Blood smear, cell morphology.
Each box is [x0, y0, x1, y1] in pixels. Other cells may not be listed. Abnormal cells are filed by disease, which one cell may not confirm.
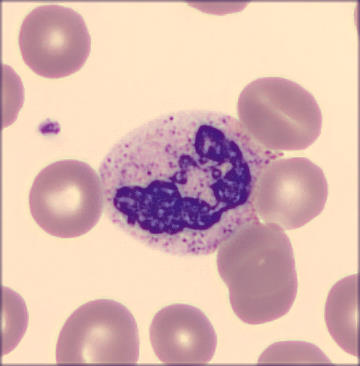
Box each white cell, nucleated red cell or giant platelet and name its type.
Neutrophil: [99, 105, 258, 258]